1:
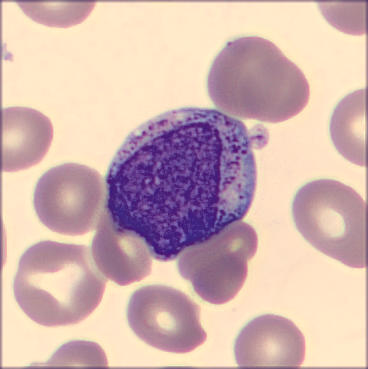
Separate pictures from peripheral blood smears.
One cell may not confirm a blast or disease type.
Myelocyte.
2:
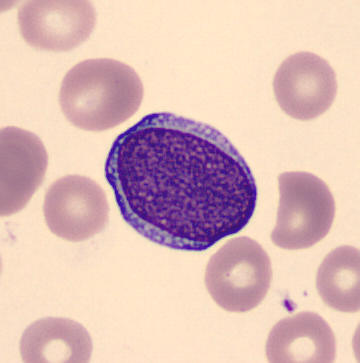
Lymphoblast.
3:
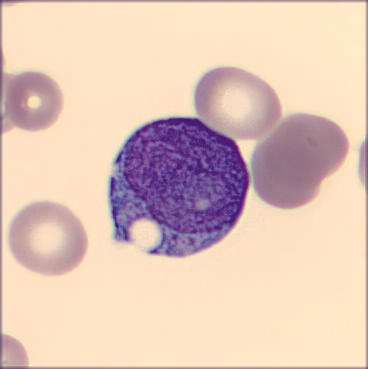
Myeloblast.